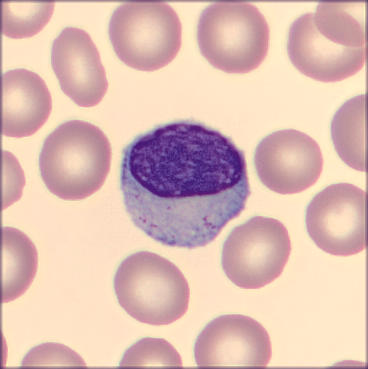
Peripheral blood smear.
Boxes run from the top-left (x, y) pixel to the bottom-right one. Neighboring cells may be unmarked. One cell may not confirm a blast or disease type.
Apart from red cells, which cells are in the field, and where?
Large granular lymphocyte: (117, 116) to (249, 251)